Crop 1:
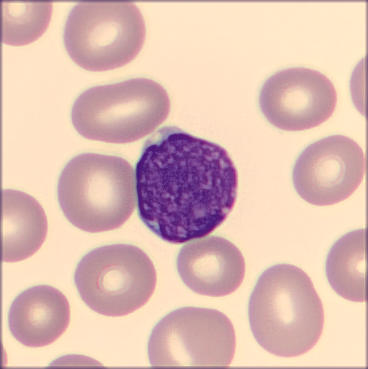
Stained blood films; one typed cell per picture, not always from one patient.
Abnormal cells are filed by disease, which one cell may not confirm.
Lymphoblast.
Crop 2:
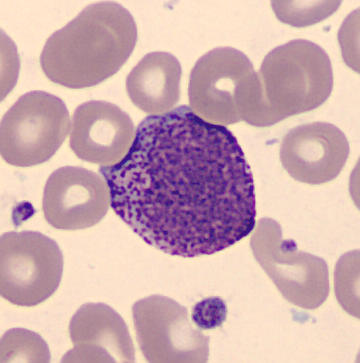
Promyelocyte.
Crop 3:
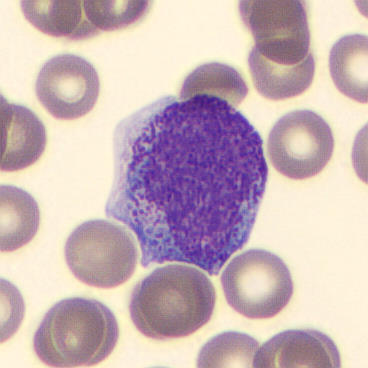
Promyelocyte.
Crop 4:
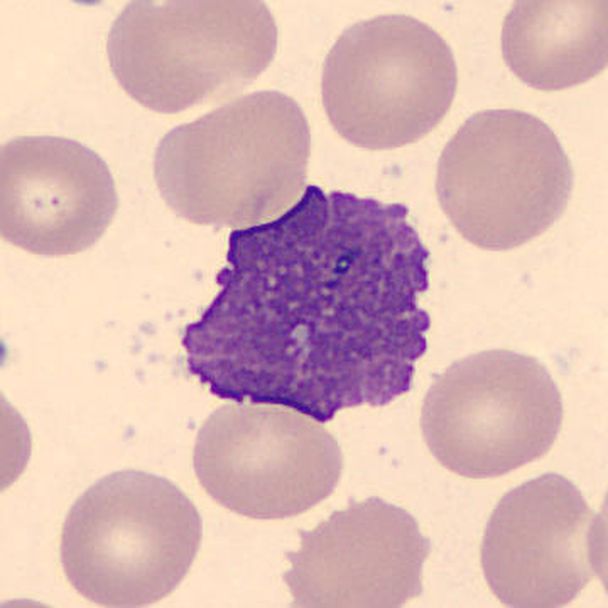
Lysed cell.